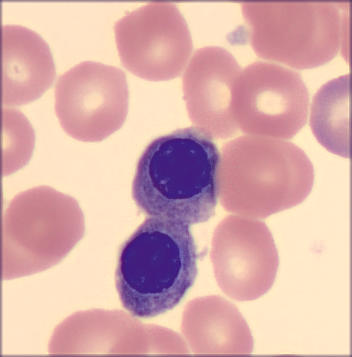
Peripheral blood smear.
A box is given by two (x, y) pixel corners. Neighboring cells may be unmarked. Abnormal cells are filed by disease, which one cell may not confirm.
Erythroblast: (113, 214)-(198, 317)
Erythroblast: (131, 127)-(221, 224)